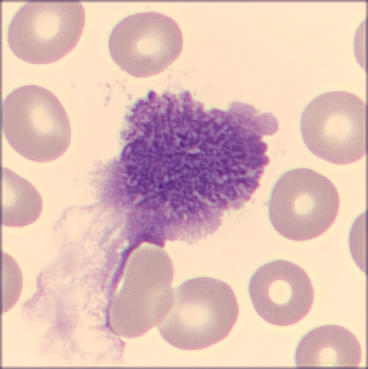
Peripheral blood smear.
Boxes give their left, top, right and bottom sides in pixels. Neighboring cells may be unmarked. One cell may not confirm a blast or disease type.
left=96, top=87, right=272, bottom=248: lysed cell